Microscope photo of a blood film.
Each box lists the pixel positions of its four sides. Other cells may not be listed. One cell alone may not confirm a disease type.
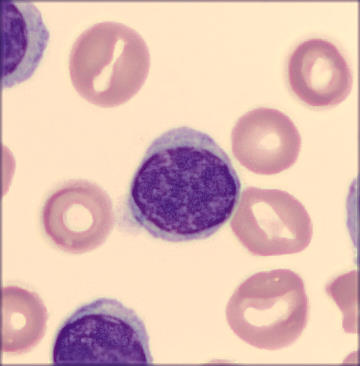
Chronic lymphocytic leukemia cell: left=124, top=125, right=240, bottom=245